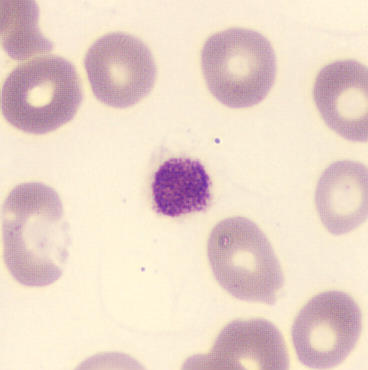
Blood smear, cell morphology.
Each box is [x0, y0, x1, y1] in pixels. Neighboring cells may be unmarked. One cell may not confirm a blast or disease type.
[145, 154, 214, 220]: giant platelet